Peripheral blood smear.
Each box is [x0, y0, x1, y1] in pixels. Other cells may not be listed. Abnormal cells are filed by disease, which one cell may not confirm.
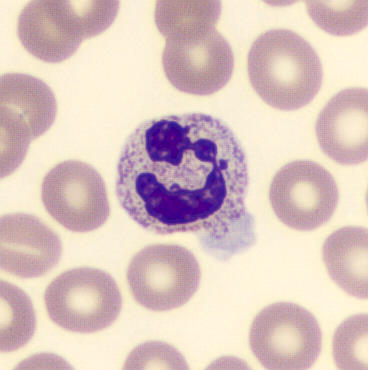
[114, 106, 253, 251]: neutrophil